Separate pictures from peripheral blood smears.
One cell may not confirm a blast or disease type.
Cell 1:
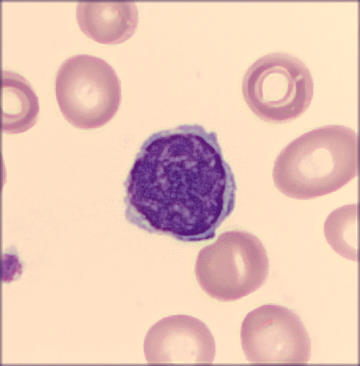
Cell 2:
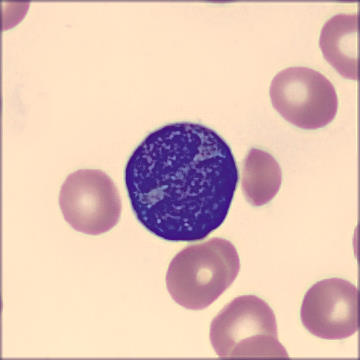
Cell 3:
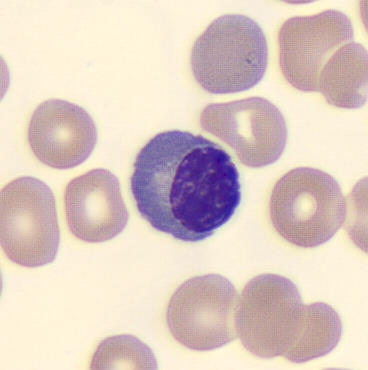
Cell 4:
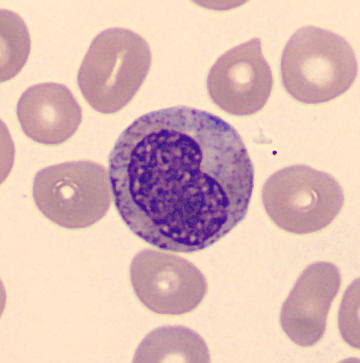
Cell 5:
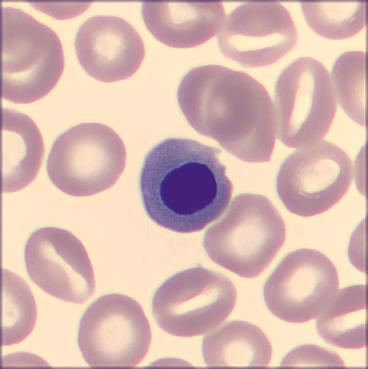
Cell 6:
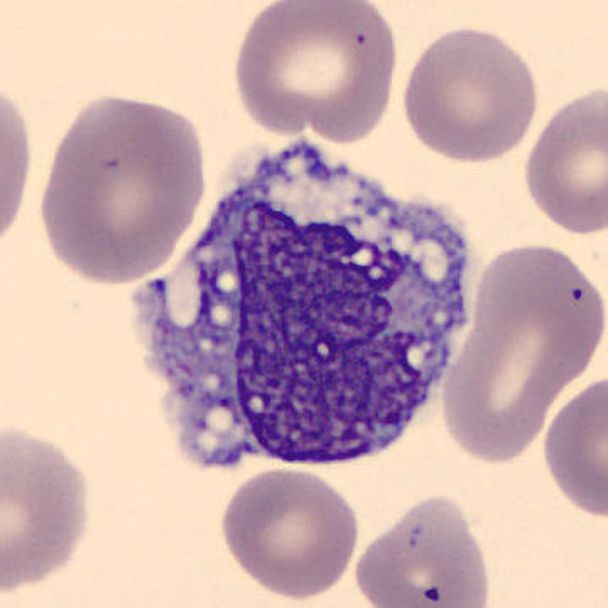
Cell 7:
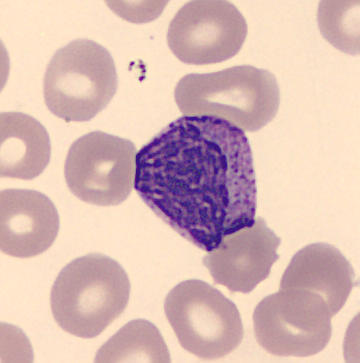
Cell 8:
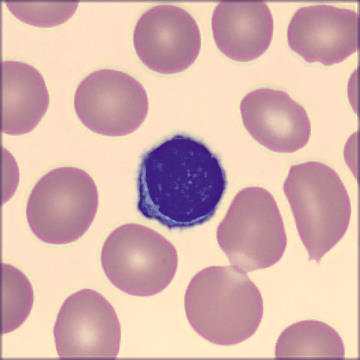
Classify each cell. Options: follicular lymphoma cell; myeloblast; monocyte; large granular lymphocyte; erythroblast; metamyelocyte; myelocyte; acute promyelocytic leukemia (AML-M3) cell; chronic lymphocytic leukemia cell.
Cell 1: chronic lymphocytic leukemia cell
Cell 2: acute promyelocytic leukemia (AML-M3) cell
Cell 3: erythroblast
Cell 4: metamyelocyte
Cell 5: erythroblast
Cell 6: monocyte
Cell 7: myelocyte
Cell 8: chronic lymphocytic leukemia cell